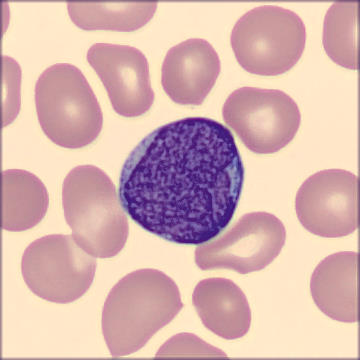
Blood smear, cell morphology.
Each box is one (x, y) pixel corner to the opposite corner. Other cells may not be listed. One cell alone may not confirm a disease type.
Undifferentiated blast: (118, 115) to (247, 245)